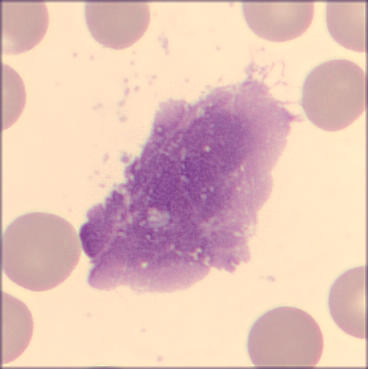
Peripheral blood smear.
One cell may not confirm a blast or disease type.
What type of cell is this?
The cell is a lysed cell.